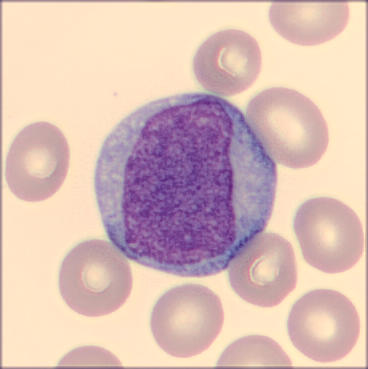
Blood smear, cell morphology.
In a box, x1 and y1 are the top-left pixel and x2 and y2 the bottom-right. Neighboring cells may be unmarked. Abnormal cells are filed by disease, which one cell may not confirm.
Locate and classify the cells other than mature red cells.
Monoblast: x1=90 y1=88 x2=279 y2=280